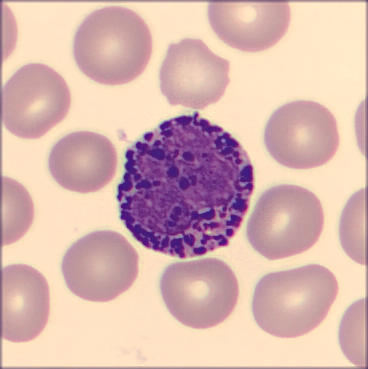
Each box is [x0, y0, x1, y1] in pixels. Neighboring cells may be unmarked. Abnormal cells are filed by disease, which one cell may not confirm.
Stained blood film.
[114, 112, 256, 260]: basophil